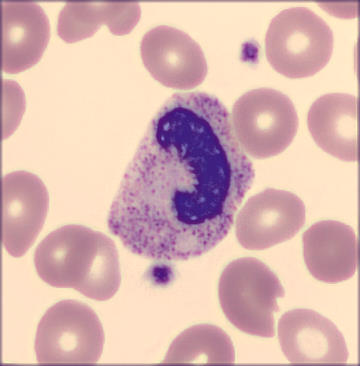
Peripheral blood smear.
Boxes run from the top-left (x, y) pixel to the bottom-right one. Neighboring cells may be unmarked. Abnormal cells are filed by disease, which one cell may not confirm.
Neutrophil: (106, 90) to (251, 261)